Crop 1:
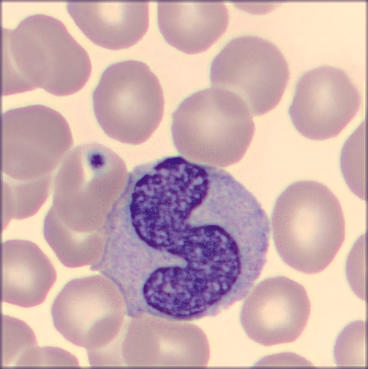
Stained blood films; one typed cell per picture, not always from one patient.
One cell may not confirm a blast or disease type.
Monocyte.
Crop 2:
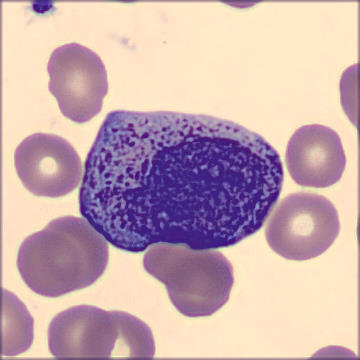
Acute promyelocytic leukemia (AML-M3) cell.